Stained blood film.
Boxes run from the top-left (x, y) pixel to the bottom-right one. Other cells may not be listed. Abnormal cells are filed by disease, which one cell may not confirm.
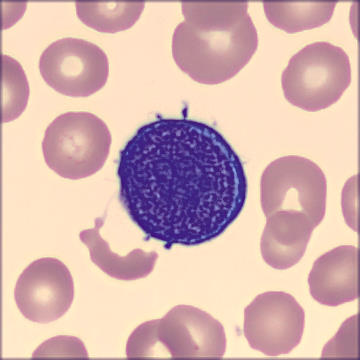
(115, 113) to (250, 250): lymphoblast